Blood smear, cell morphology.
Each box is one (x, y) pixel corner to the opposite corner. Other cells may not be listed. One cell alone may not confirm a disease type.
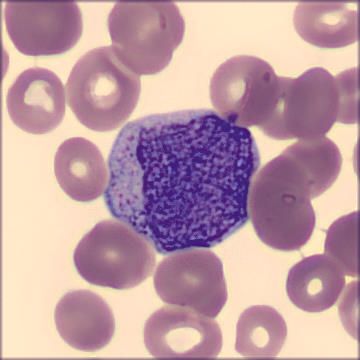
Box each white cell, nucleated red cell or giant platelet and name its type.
Acute promyelocytic leukemia (AML-M3) cell: (105, 107) to (259, 254)